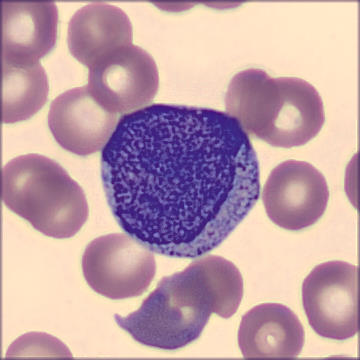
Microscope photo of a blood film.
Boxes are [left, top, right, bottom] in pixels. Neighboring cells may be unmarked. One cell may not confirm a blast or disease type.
[100, 103, 261, 258]: acute promyelocytic leukemia (AML-M3) cell